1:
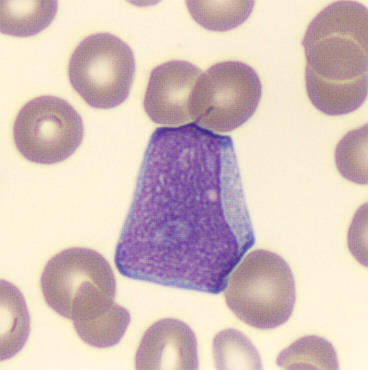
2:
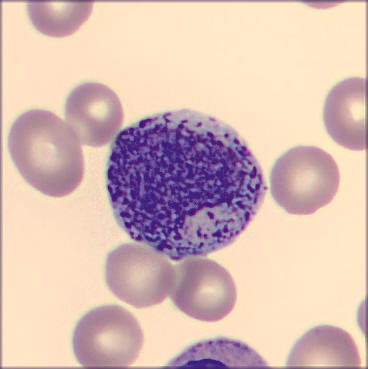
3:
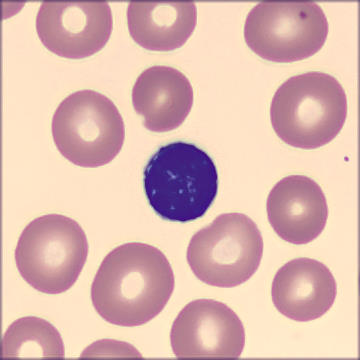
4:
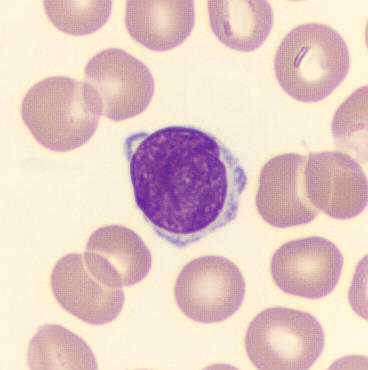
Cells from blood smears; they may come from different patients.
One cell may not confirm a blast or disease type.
1: undifferentiated blast
2: myelocyte
3: chronic lymphocytic leukemia cell
4: Sézary cell